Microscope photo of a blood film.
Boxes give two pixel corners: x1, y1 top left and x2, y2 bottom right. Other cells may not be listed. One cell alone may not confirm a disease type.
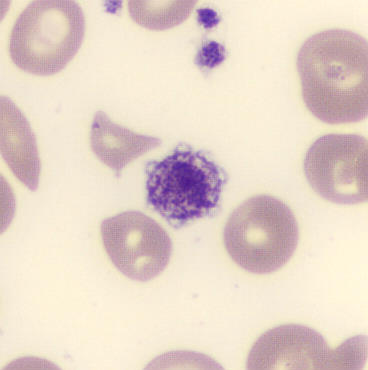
Giant platelet: x1=144 y1=141 x2=227 y2=228